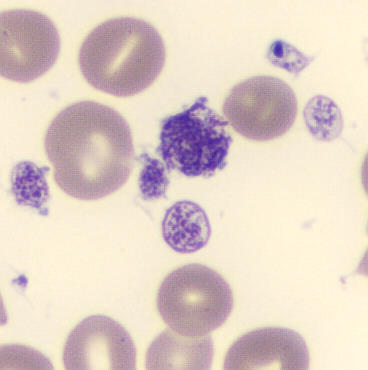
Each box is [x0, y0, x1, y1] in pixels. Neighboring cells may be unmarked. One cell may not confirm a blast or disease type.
Microscope photo of a blood film.
[155, 98, 232, 179]: giant platelet